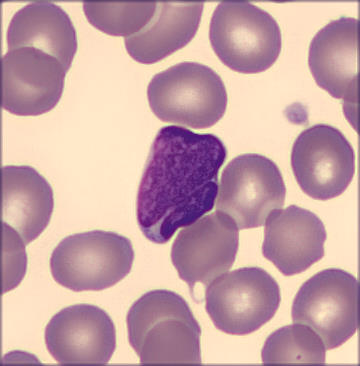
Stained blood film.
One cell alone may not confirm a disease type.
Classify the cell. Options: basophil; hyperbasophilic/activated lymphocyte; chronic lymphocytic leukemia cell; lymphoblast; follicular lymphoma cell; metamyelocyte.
Follicular lymphoma cell.